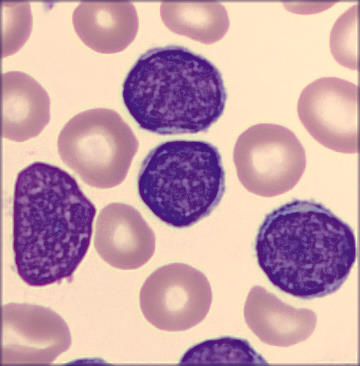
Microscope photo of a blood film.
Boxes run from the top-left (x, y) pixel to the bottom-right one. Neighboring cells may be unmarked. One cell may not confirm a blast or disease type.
Lysed cell: (9, 160) to (87, 283)
Chronic lymphocytic leukemia cell: (121, 43) to (228, 136)
Chronic lymphocytic leukemia cell: (135, 136) to (227, 227)
Chronic lymphocytic leukemia cell: (252, 196) to (355, 300)
4 cells are marked: chronic lymphocytic leukemia cell (3) and lysed cell (1).